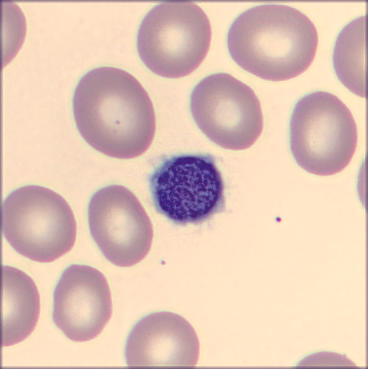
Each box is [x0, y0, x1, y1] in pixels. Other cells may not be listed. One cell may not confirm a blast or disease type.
Peripheral blood smear.
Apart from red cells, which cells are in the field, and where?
Giant platelet: [146, 152, 227, 224]